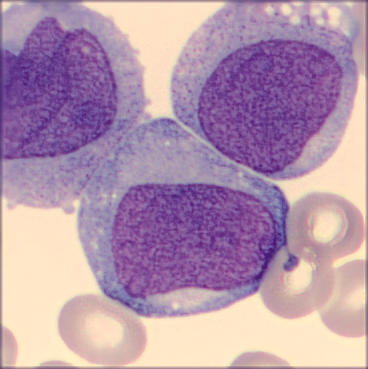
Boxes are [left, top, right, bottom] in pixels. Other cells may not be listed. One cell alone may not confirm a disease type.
Stained blood film.
Monoblast: [2, 3, 149, 215]
Monoblast: [78, 116, 288, 320]
Monoblast: [167, 4, 358, 183]
3 cells are marked: monoblast (3).